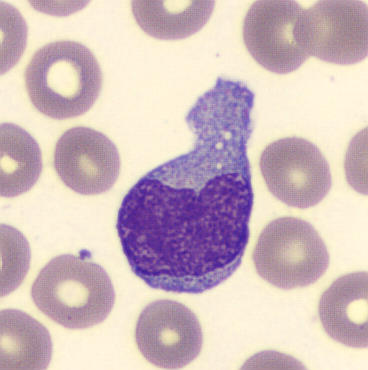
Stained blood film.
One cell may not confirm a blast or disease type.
The cell is a monocyte.